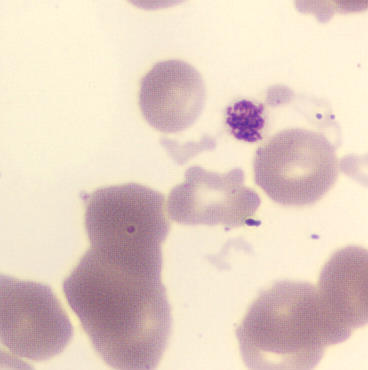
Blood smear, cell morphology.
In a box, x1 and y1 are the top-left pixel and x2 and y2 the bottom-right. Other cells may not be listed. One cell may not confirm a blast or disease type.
Giant platelet: x1=217 y1=80 x2=275 y2=150